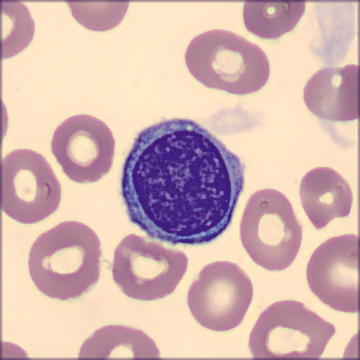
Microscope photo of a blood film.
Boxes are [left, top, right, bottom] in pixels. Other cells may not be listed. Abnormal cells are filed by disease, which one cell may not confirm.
[119, 118, 246, 250]: mantle cell lymphoma cell